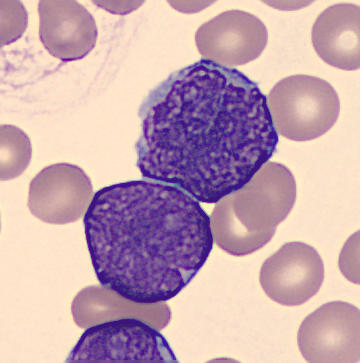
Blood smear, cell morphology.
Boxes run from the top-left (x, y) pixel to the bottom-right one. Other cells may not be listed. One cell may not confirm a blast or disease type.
Lymphoblast: (82, 176) to (214, 305)
Lymphoblast: (132, 58) to (278, 204)